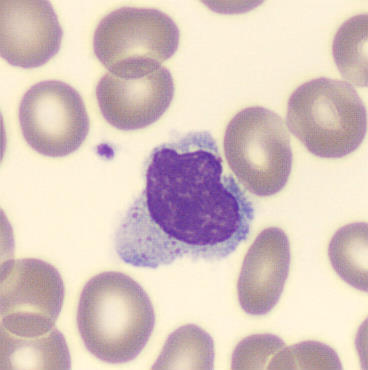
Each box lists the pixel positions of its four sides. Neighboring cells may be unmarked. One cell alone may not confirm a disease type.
Blood smear, cell morphology.
left=111, top=125, right=254, bottom=269: large granular lymphocyte